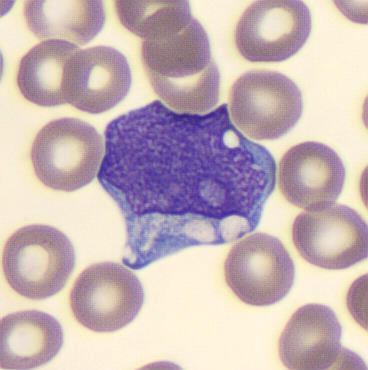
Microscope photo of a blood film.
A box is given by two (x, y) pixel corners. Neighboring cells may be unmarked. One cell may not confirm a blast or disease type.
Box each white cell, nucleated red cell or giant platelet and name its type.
Myeloblast: (93, 94)-(279, 272)